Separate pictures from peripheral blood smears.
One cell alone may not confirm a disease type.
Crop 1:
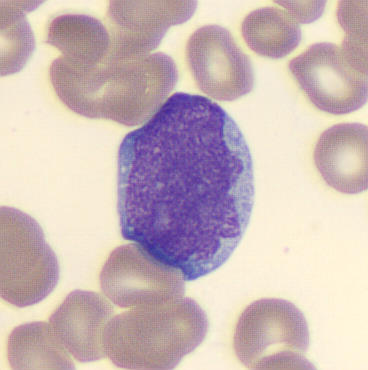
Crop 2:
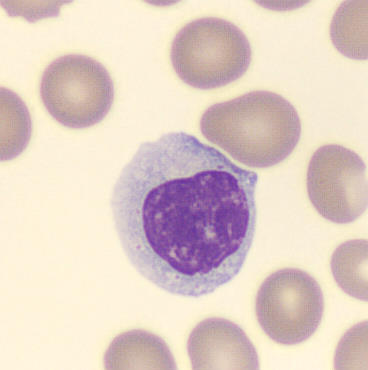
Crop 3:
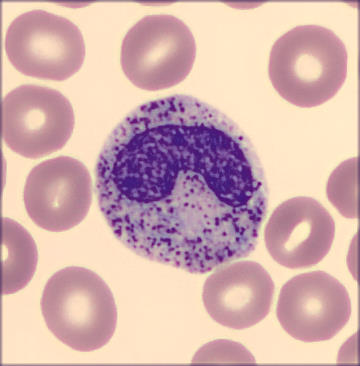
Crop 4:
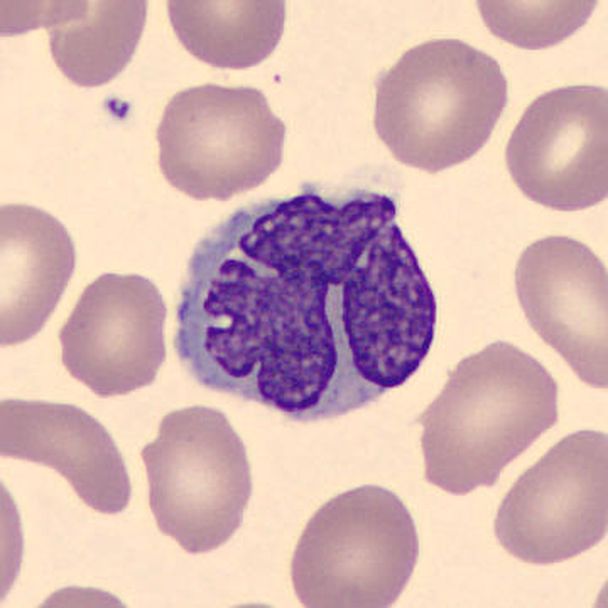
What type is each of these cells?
Crop 1: undifferentiated blast
Crop 2: large granular lymphocyte
Crop 3: metamyelocyte
Crop 4: monocyte